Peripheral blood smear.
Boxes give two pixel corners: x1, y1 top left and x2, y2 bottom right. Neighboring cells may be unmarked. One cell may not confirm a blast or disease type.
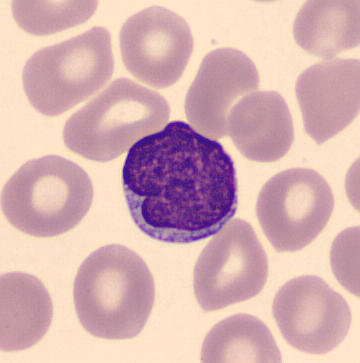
Chronic lymphocytic leukemia cell: x1=120 y1=120 x2=239 y2=246